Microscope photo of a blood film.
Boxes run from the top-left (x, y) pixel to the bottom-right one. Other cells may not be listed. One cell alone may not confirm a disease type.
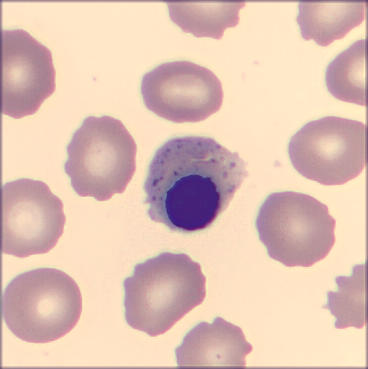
Erythroblast: (143, 133) to (244, 233)